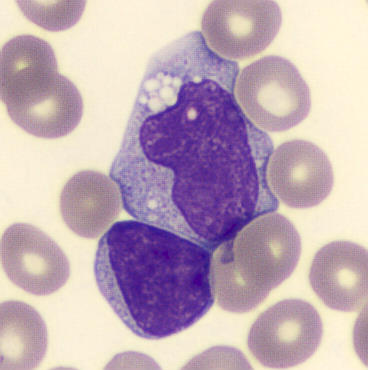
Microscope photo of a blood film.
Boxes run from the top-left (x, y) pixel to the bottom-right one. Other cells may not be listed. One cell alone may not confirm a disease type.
Monocyte: (108, 32) to (275, 251)